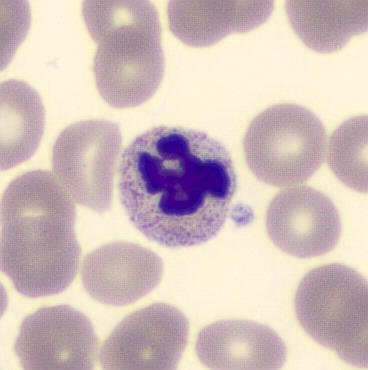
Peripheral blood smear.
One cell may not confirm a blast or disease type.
The cell is a neutrophil.